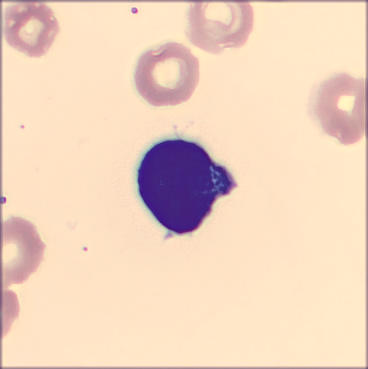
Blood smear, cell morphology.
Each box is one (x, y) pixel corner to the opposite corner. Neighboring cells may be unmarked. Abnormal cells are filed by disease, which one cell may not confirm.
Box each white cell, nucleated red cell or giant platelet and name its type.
Lymphoblast: (132, 135) to (232, 236)